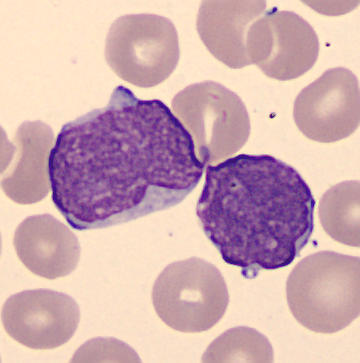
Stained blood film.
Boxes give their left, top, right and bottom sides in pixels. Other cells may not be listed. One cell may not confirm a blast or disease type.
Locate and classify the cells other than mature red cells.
Mantle cell lymphoma cell: left=44, top=84, right=202, bottom=230
Mantle cell lymphoma cell: left=196, top=152, right=315, bottom=272